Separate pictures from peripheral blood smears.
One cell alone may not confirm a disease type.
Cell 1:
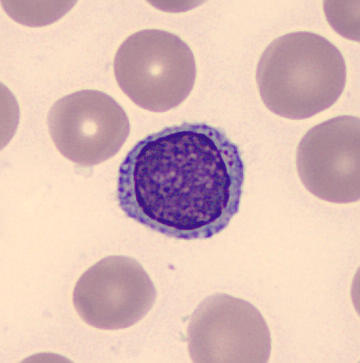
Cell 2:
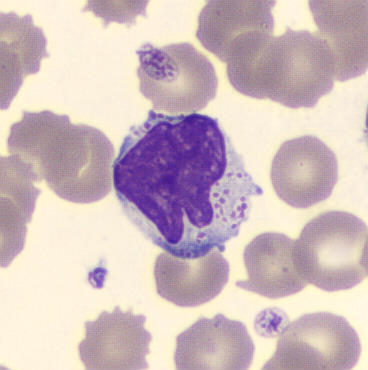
Cell 1: chronic lymphocytic leukemia cell
Cell 2: large granular lymphocyte